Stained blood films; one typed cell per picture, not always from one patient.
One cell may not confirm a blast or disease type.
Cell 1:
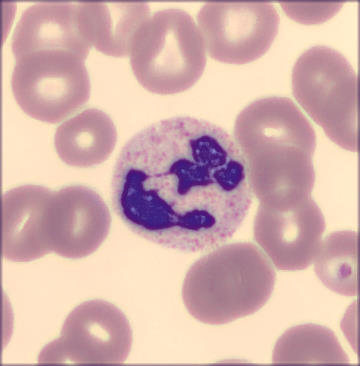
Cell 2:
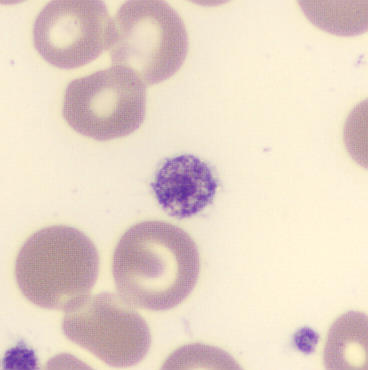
Cell 1: neutrophil
Cell 2: giant platelet